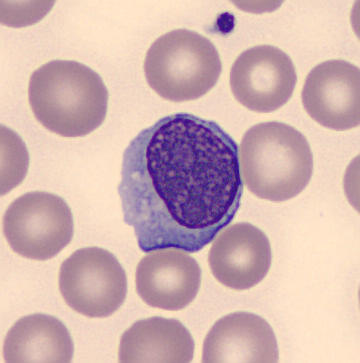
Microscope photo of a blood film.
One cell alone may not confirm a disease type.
Cell type: hyperbasophilic/activated lymphocyte.